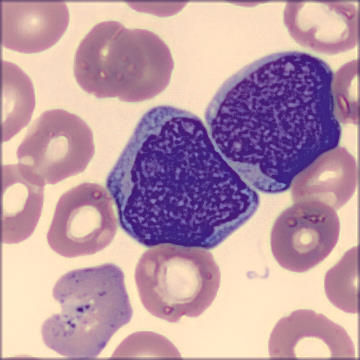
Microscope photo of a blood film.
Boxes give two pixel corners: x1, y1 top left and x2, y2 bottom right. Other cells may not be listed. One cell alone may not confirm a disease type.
x1=105 y1=103 x2=260 y2=251: undifferentiated blast
x1=205 y1=49 x2=344 y2=190: undifferentiated blast